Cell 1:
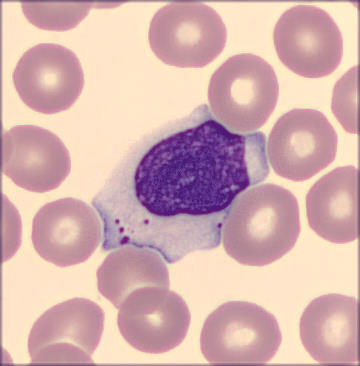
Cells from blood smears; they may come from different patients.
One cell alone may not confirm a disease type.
Large granular lymphocyte.
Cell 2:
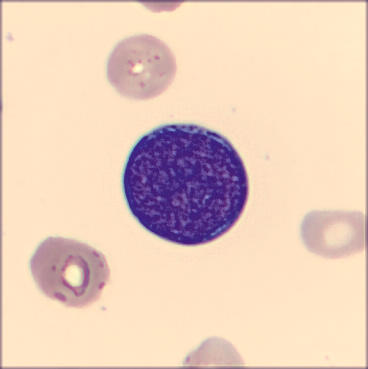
Lymphoblast.
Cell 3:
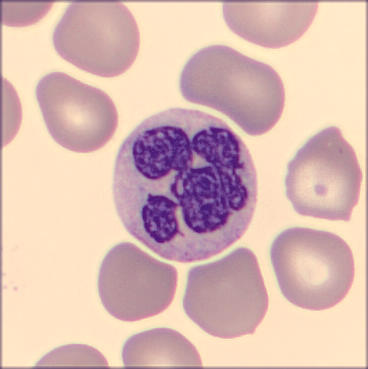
Neutrophil.